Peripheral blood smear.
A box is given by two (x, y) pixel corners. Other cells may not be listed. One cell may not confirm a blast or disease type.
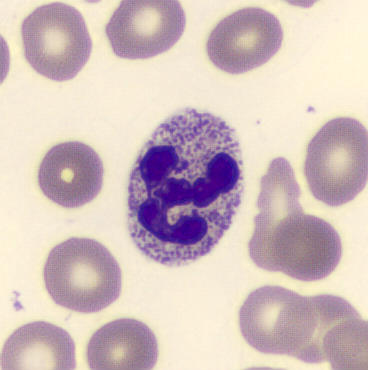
(122, 106)-(249, 269): neutrophil